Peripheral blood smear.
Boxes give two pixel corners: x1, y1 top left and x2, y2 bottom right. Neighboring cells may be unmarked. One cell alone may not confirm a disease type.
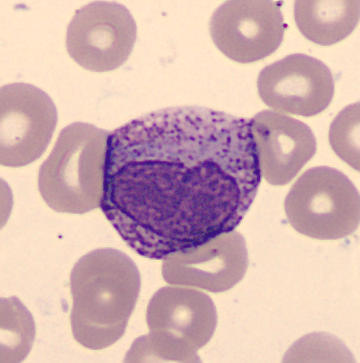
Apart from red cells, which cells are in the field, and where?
Myelocyte: x1=91 y1=103 x2=262 y2=263